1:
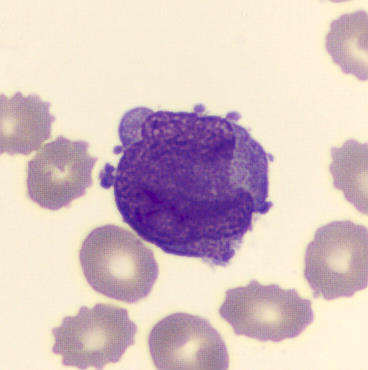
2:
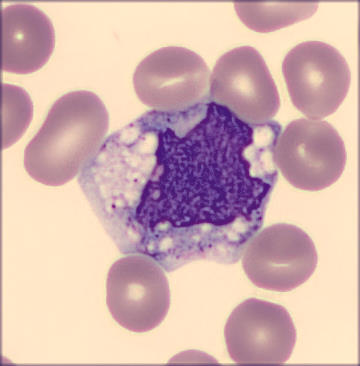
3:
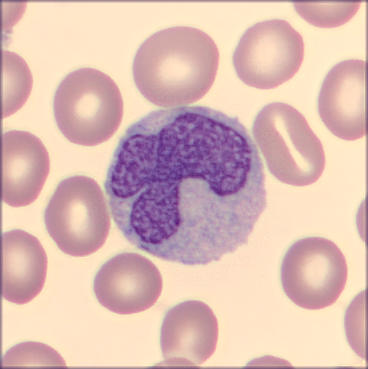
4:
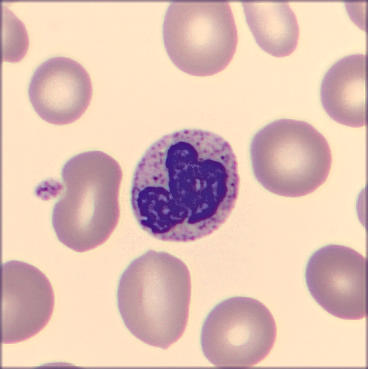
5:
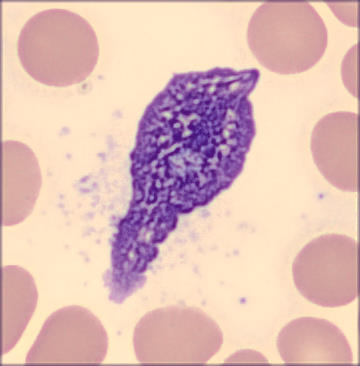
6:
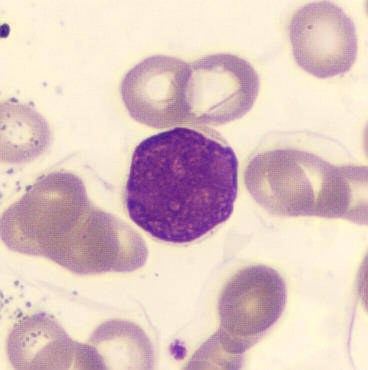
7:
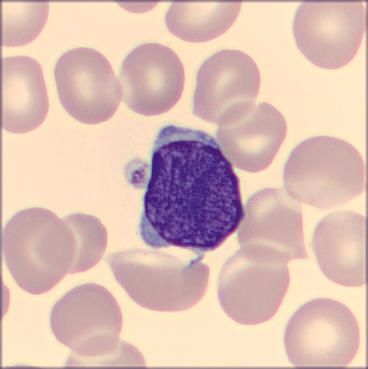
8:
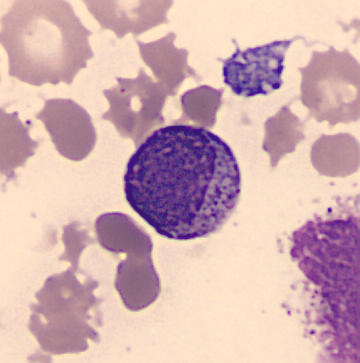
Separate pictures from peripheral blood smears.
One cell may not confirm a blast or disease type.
1: acute promyelocytic leukemia (AML-M3) cell
2: monocyte
3: monocyte
4: neutrophil
5: lysed cell
6: lymphoblast
7: Sézary cell
8: myelocyte